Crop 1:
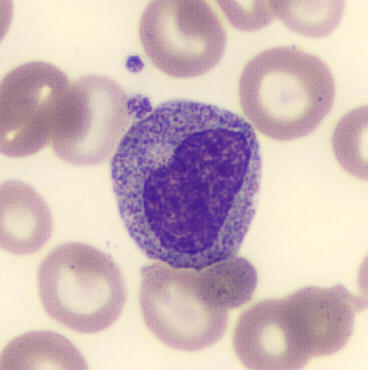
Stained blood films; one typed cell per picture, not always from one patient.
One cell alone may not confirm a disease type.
Myelocyte.
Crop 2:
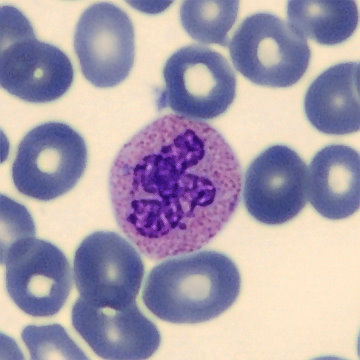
Neutrophil.
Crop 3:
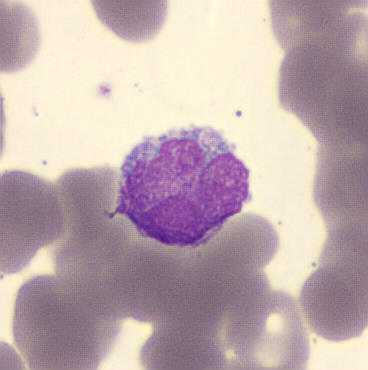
Monoblast.
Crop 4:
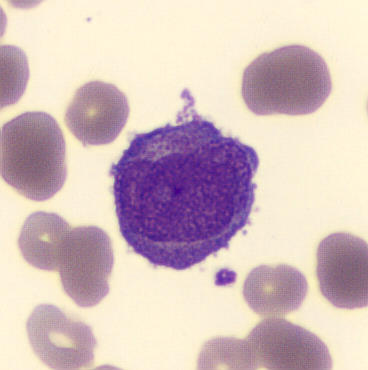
Acute promyelocytic leukemia (AML-M3) cell.
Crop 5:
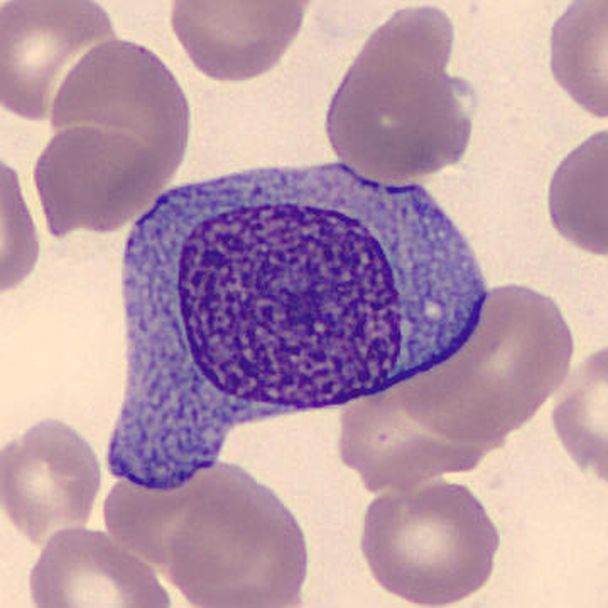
Monoblast.
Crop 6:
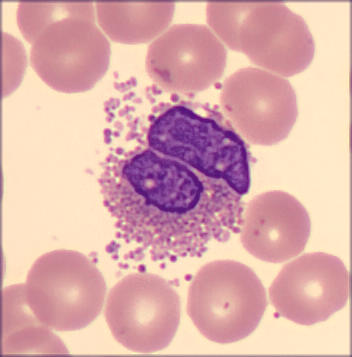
Eosinophil.